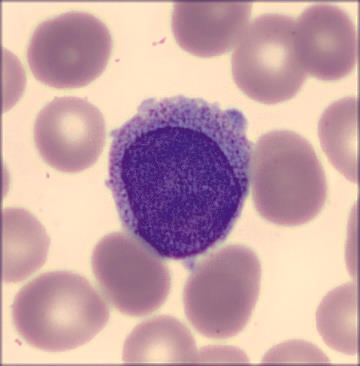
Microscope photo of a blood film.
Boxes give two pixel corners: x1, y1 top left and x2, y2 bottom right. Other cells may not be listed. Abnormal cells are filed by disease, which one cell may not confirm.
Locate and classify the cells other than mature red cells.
Acute promyelocytic leukemia (AML-M3) cell: x1=104 y1=94 x2=253 y2=260